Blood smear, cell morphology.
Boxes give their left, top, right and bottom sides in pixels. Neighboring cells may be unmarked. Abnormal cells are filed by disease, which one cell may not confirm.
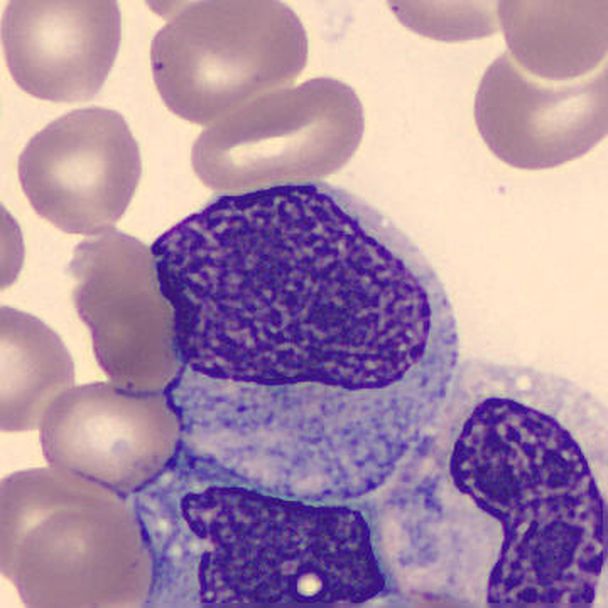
left=122, top=184, right=483, bottom=608: monocyte